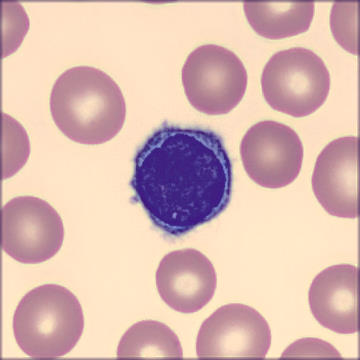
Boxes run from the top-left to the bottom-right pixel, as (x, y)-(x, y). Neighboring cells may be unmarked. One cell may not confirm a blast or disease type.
Microscope photo of a blood film.
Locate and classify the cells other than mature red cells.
Chronic lymphocytic leukemia cell: (129, 120)-(234, 237)